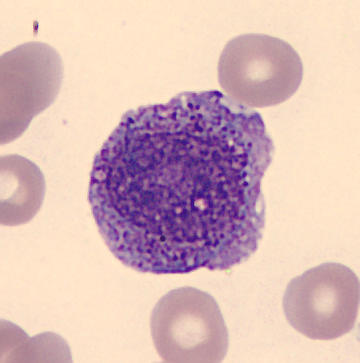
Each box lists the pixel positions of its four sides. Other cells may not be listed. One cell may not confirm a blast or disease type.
Stained blood film.
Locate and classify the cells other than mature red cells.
Promyelocyte: left=85, top=86, right=269, bottom=279